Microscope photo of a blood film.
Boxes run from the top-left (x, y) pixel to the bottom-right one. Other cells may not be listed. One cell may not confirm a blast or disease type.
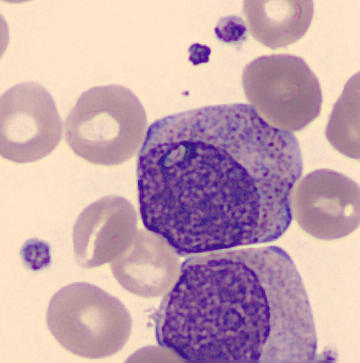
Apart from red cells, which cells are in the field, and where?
Myelocyte: (135, 102) to (302, 255)
Myelocyte: (141, 278) to (354, 361)